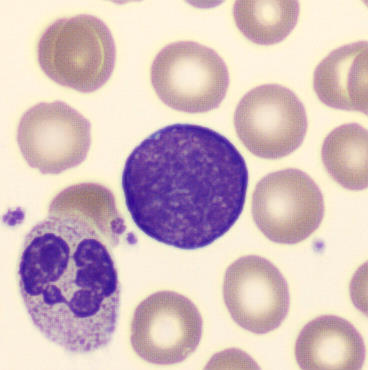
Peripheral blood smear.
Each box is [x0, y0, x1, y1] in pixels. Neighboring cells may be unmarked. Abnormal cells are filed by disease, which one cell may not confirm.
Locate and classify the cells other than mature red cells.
Neutrophil: [15, 214, 124, 355]
Mantle cell lymphoma cell: [119, 120, 252, 251]